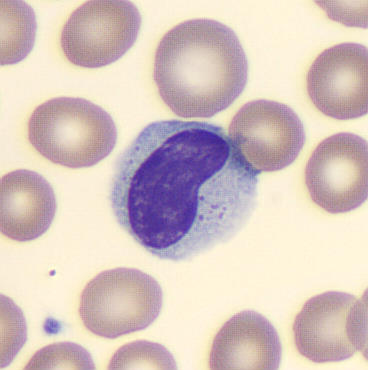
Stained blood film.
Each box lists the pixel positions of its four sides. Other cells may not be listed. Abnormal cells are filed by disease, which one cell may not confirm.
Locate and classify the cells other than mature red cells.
Large granular lymphocyte: left=106, top=116, right=261, bottom=263